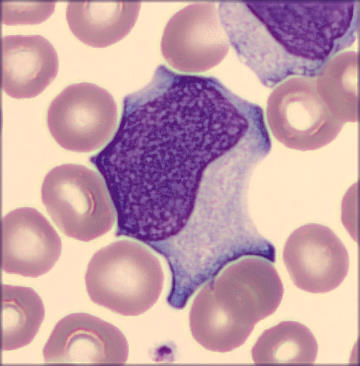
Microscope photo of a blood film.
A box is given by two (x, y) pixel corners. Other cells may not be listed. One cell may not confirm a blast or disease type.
(93, 60)-(275, 310): hyperbasophilic/activated lymphocyte